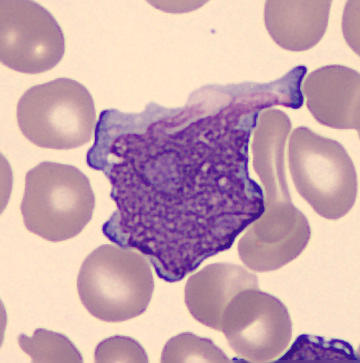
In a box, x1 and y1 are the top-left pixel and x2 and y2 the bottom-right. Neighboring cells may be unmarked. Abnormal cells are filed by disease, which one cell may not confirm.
Peripheral blood smear.
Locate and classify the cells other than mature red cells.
Myeloblast: x1=87 y1=86 x2=267 y2=284
Myeloblast: x1=248 y1=332 x2=360 y2=363